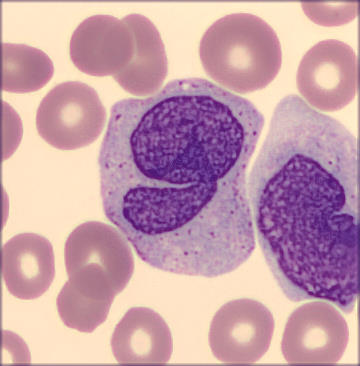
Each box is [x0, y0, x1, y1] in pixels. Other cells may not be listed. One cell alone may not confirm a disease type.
Peripheral blood smear.
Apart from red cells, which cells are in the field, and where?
Monocyte: [95, 76, 263, 279]
Monocyte: [246, 94, 358, 313]